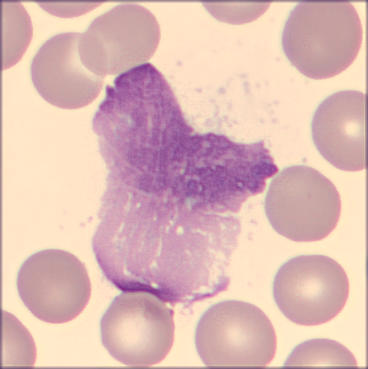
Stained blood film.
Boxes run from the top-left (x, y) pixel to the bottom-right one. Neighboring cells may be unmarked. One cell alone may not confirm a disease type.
(73, 62) to (272, 289): lysed cell